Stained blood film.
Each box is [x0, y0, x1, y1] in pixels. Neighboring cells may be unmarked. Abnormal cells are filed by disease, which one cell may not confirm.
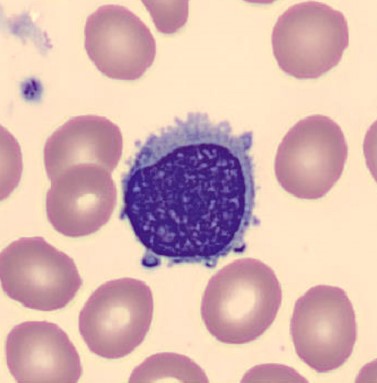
[120, 108, 258, 270]: mantle cell lymphoma cell